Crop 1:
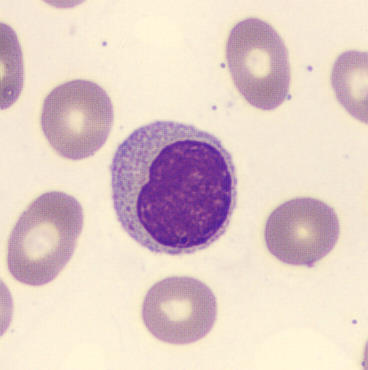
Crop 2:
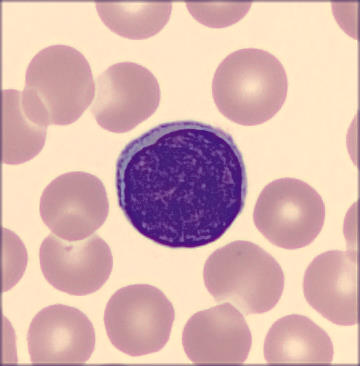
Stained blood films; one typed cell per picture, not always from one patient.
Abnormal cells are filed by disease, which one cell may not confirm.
Crop 1: large granular lymphocyte
Crop 2: Sézary cell